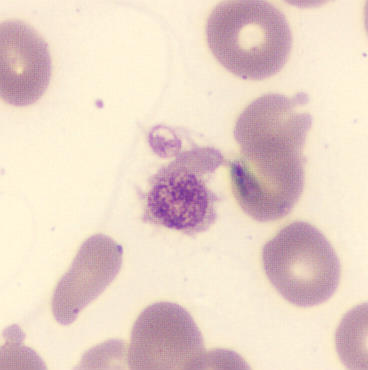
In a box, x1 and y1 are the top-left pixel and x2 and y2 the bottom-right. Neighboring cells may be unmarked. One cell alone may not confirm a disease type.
Stained blood film.
Giant platelet: x1=133 y1=134 x2=225 y2=240